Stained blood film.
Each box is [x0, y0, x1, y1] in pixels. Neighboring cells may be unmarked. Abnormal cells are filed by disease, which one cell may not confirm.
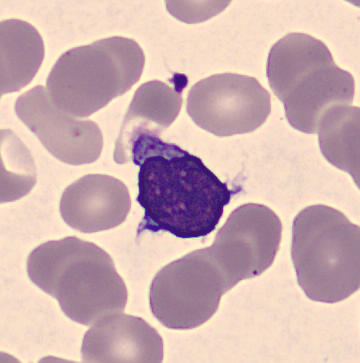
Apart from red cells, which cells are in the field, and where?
Lymphocyte: [133, 131, 229, 239]